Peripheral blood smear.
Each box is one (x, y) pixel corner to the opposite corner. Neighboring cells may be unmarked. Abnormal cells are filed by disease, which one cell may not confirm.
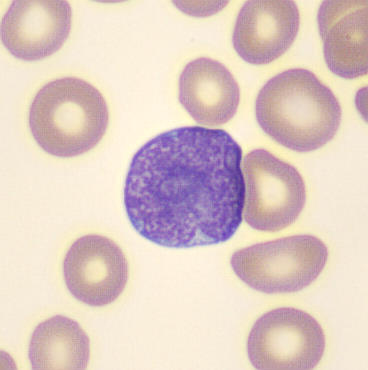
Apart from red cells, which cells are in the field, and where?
Undifferentiated blast: (120, 122) to (246, 252)